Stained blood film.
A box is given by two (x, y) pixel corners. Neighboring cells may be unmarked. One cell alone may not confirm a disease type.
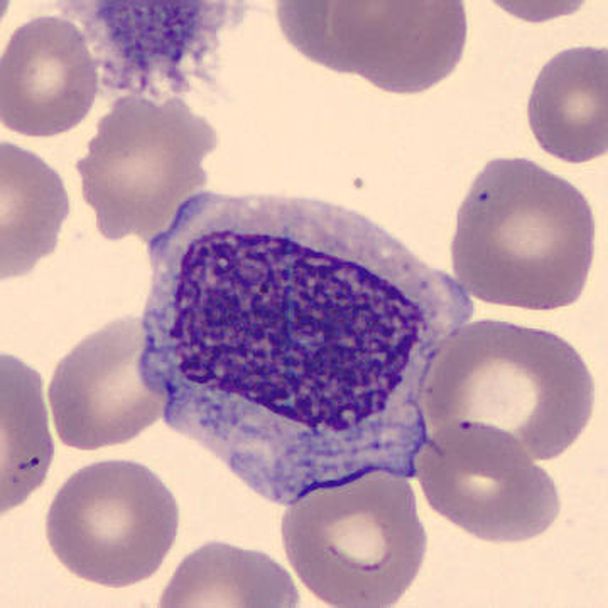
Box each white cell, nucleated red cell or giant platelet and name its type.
Monocyte: (136, 188)-(466, 503)